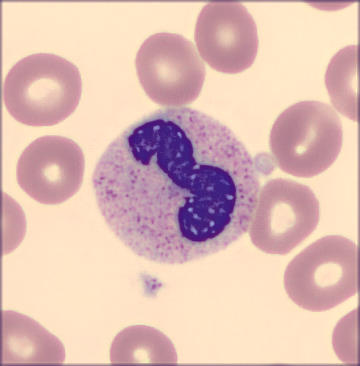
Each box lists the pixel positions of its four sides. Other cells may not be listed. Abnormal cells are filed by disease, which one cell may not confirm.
Blood smear, cell morphology.
Neutrophil: left=92, top=104, right=258, bottom=267